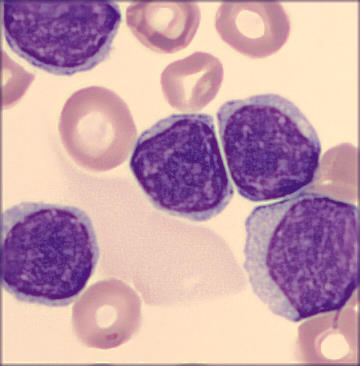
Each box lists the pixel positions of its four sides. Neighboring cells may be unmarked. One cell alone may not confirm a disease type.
Blood smear, cell morphology.
left=0, top=0, right=109, bottom=81: chronic lymphocytic leukemia cell
left=0, top=200, right=97, bottom=307: chronic lymphocytic leukemia cell
left=128, top=112, right=231, bottom=221: chronic lymphocytic leukemia cell
left=217, top=90, right=319, bottom=203: chronic lymphocytic leukemia cell
left=242, top=192, right=358, bottom=321: chronic lymphocytic leukemia cell
5 cells are marked: chronic lymphocytic leukemia cell (5).